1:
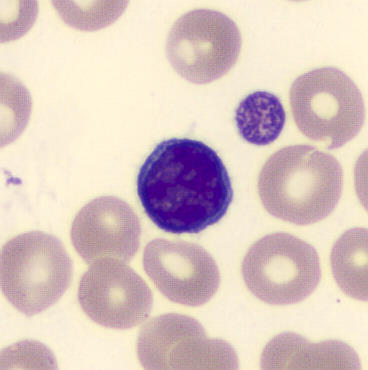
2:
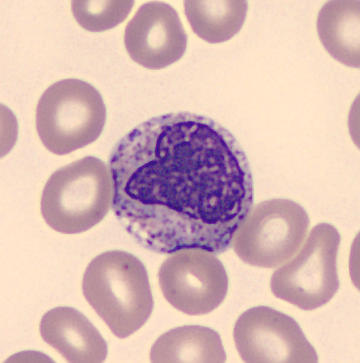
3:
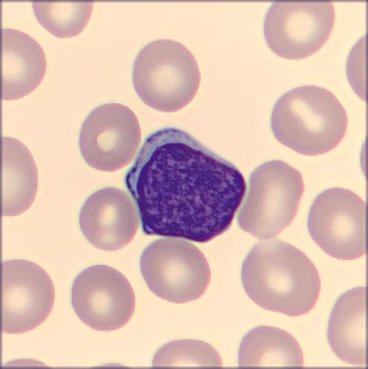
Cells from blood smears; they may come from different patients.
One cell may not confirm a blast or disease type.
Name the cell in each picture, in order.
1: lymphocyte
2: metamyelocyte
3: chronic lymphocytic leukemia cell